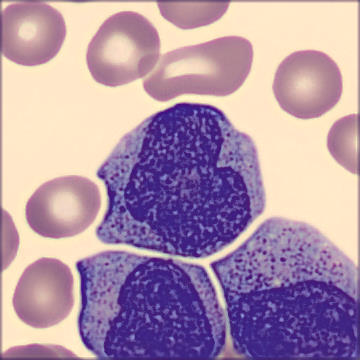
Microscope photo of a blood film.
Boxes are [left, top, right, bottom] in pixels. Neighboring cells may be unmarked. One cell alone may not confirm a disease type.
Acute promyelocytic leukemia (AML-M3) cell: [94, 100, 267, 262]